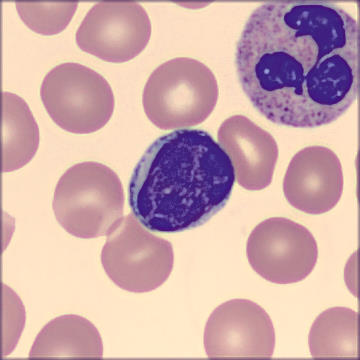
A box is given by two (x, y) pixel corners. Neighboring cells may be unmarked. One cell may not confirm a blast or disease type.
Stained blood film.
Chronic lymphocytic leukemia cell: (127, 127)-(236, 234)